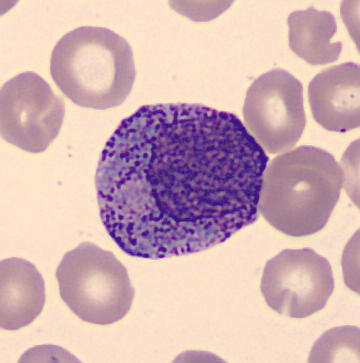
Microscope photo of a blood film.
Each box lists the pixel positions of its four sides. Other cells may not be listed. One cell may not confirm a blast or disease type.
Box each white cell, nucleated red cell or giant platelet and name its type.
Promyelocyte: left=91, top=98, right=269, bottom=259